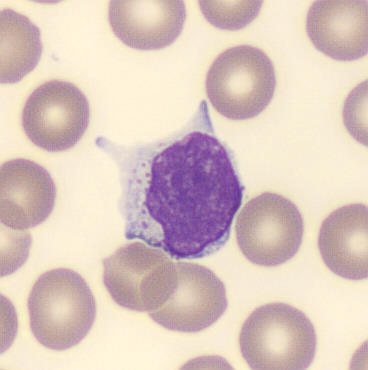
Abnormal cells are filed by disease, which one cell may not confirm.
Peripheral blood smear.
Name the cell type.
The cell is a large granular lymphocyte.